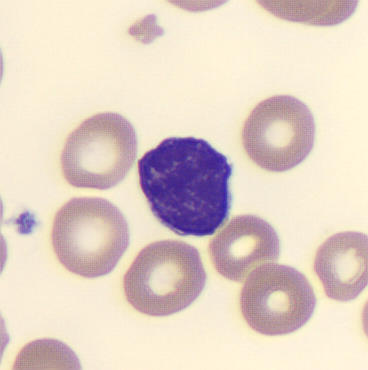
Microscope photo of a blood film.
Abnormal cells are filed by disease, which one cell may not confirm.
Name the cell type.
Lymphoblast.